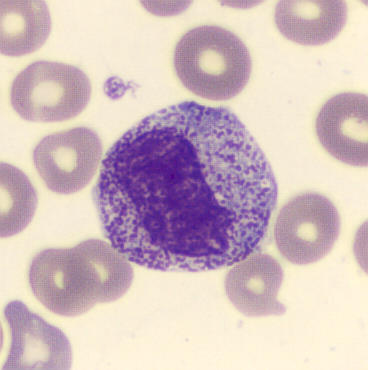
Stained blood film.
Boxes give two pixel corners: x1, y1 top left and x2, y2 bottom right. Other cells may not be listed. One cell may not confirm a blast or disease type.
x1=91 y1=98 x2=281 y2=275: metamyelocyte